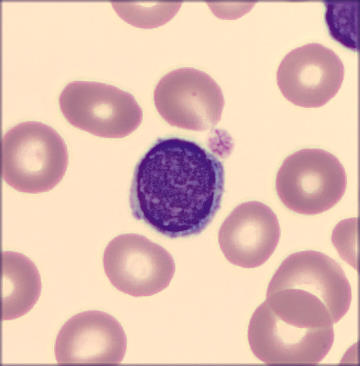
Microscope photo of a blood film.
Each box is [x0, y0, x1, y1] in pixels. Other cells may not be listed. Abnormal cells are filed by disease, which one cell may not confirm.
[129, 134, 224, 238]: chronic lymphocytic leukemia cell
[321, 1, 360, 54]: chronic lymphocytic leukemia cell